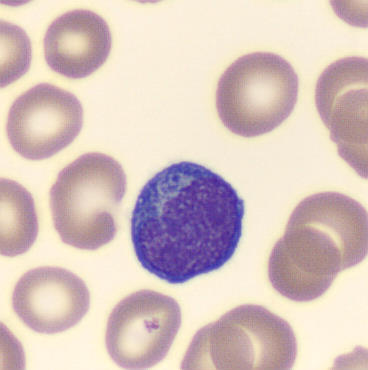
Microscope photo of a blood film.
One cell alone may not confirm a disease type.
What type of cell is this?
The cell is a hyperbasophilic/activated lymphocyte.